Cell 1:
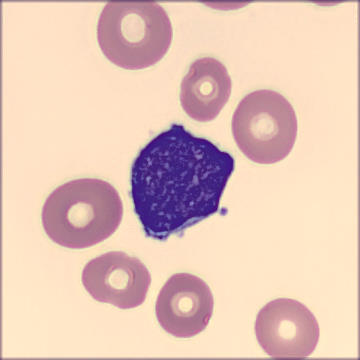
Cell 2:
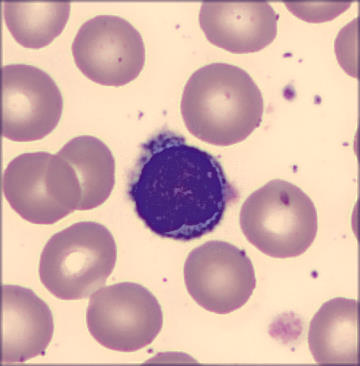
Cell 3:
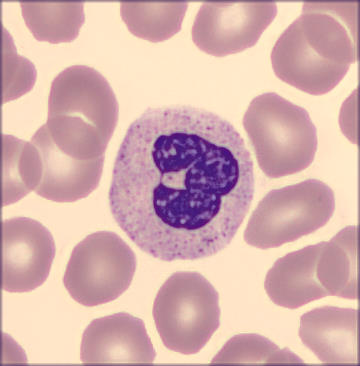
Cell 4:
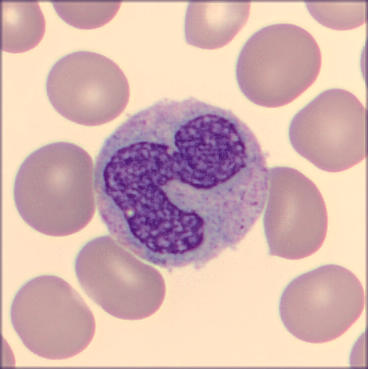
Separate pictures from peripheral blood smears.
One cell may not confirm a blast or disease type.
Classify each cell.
Cell 1: lymphoblast
Cell 2: large granular lymphocyte
Cell 3: neutrophil
Cell 4: monocyte